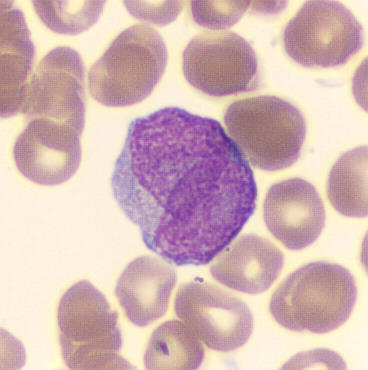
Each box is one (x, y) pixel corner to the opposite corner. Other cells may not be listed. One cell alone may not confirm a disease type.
Stained blood film.
Acute promyelocytic leukemia (AML-M3) cell: (108, 106) to (258, 268)